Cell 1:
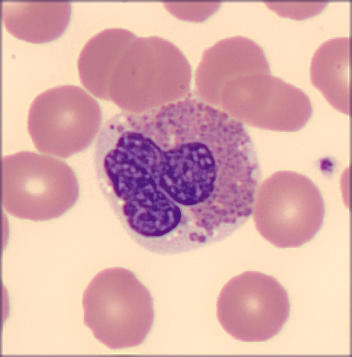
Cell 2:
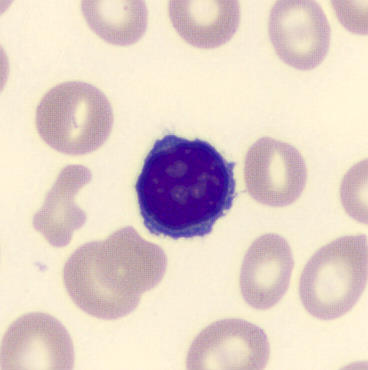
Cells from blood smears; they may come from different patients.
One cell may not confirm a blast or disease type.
Cell 1: eosinophil
Cell 2: lymphocyte